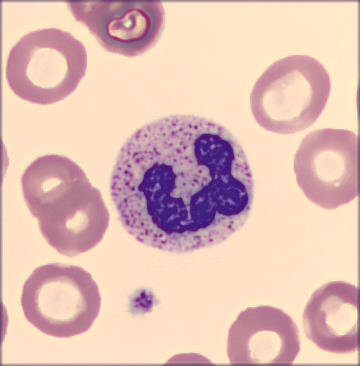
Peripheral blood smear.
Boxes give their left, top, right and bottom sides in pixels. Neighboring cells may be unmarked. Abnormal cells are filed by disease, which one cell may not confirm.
Neutrophil: left=108, top=113, right=256, bottom=257